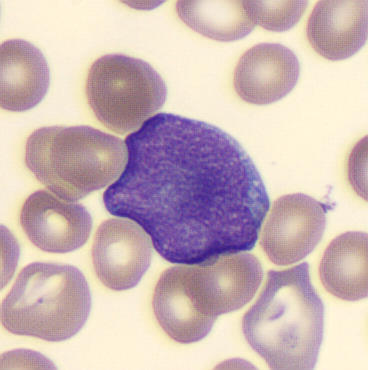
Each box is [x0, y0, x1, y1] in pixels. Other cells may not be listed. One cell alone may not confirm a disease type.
Microscope photo of a blood film.
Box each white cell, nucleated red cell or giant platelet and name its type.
Myeloblast: [101, 108, 275, 267]